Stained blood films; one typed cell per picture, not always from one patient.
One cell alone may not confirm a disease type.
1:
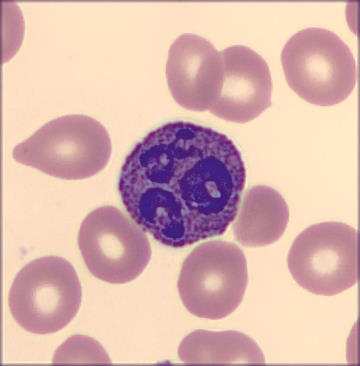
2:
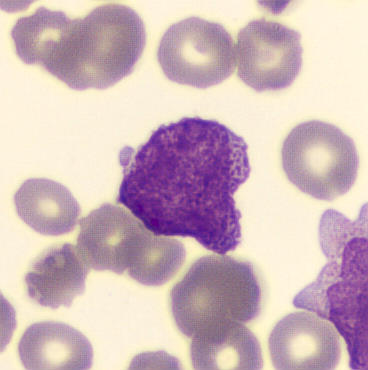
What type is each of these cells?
1: eosinophil
2: acute promyelocytic leukemia (AML-M3) cell